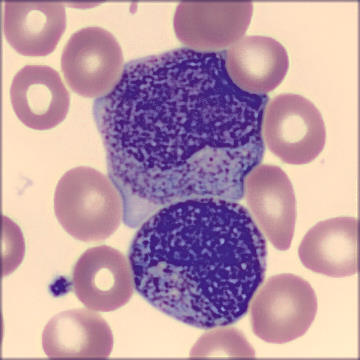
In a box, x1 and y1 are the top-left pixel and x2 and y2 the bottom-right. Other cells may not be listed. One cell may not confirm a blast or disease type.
Microscope photo of a blood film.
Promyelocyte: x1=93 y1=45 x2=269 y2=227